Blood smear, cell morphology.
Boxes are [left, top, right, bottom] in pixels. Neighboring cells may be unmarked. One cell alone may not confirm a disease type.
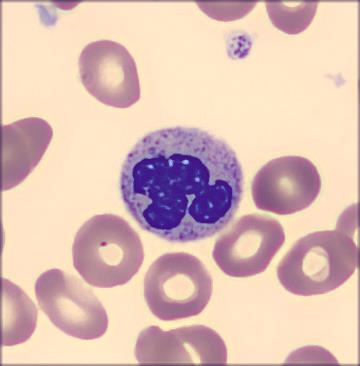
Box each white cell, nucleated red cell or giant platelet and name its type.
Neutrophil: [118, 123, 244, 245]